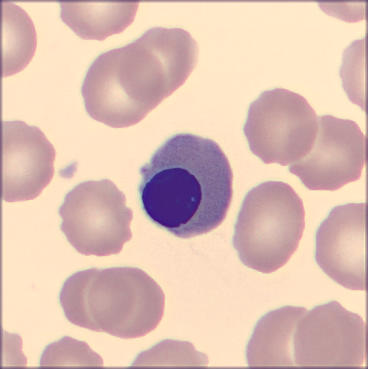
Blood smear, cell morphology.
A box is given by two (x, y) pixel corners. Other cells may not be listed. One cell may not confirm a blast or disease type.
(137, 133)-(233, 239): erythroblast